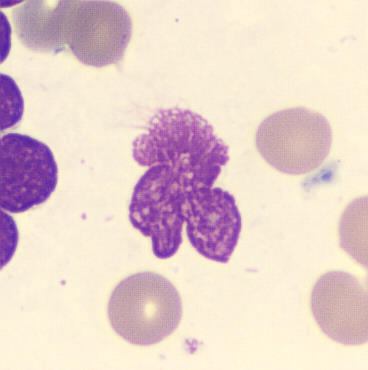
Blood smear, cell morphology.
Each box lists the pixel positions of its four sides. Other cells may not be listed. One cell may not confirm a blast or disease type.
left=127, top=101, right=236, bottom=262: lysed cell